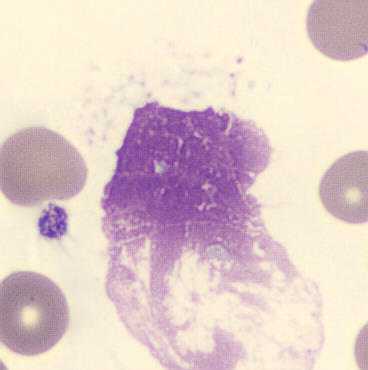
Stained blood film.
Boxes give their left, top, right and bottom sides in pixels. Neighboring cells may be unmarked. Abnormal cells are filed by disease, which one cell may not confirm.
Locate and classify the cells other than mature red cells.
Lysed cell: left=98, top=89, right=299, bottom=331